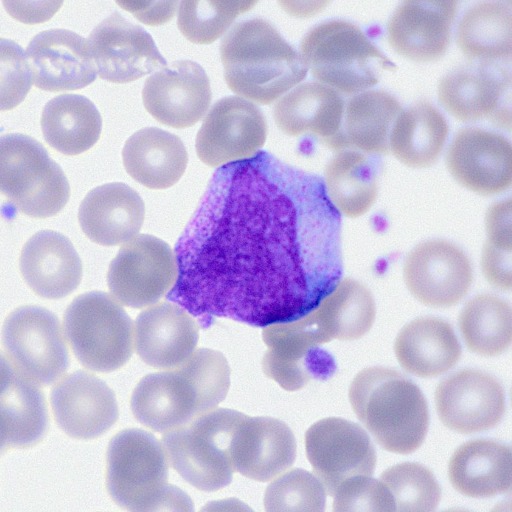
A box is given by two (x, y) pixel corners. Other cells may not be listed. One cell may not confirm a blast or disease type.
Stained blood film.
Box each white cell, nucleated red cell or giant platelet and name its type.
Promyelocyte: (170, 150)-(344, 329)